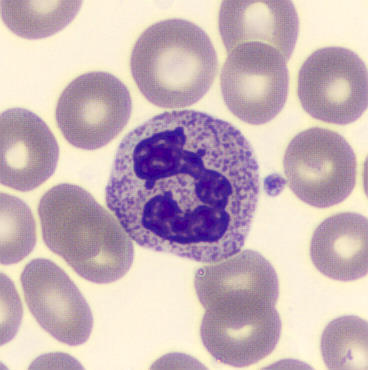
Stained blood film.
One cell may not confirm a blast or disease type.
Classified as a neutrophil.